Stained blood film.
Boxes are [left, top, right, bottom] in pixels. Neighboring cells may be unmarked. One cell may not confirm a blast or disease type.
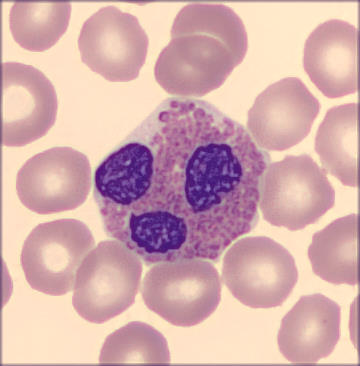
Eosinophil: [93, 95, 265, 265]